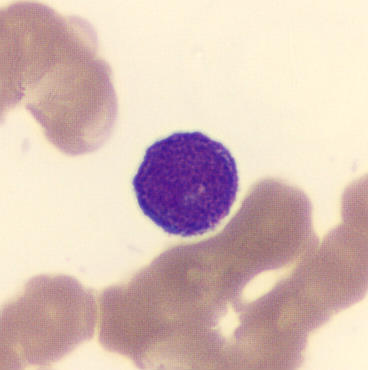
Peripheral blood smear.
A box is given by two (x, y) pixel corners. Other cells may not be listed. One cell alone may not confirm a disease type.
Acute promyelocytic leukemia (AML-M3) cell: (130, 124)-(242, 240)